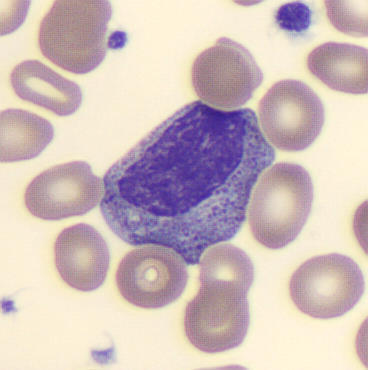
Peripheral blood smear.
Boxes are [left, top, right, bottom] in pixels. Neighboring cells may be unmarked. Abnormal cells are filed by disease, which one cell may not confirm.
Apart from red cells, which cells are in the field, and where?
Myelocyte: [96, 98, 276, 265]